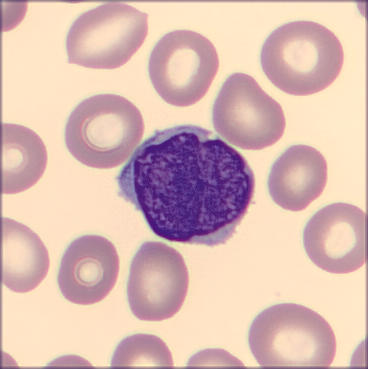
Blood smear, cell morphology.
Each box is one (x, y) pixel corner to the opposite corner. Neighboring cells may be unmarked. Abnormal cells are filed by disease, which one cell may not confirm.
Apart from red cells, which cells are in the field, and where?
Sézary cell: (117, 121) to (256, 248)